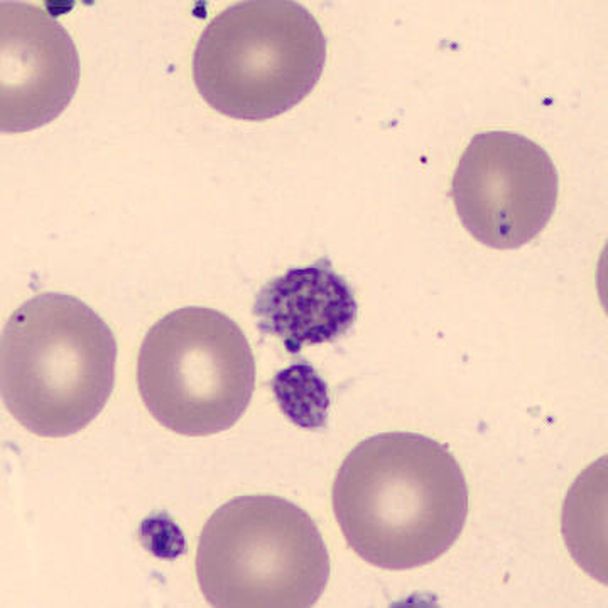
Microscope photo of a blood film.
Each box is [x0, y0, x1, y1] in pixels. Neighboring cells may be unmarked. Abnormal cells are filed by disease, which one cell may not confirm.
Giant platelet: [258, 265, 362, 365]